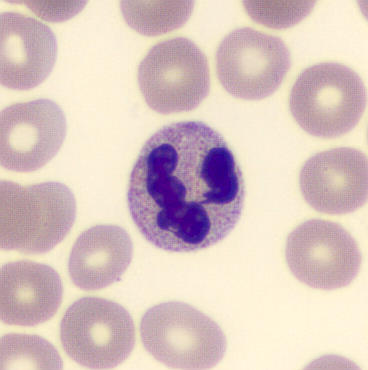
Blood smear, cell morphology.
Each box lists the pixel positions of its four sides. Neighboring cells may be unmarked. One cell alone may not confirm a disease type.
left=125, top=118, right=248, bottom=255: neutrophil